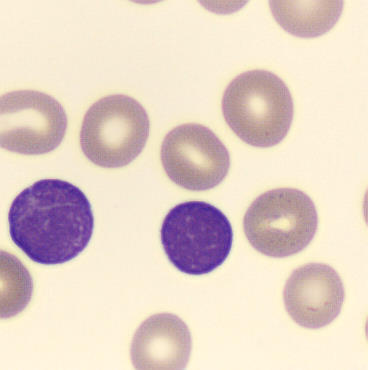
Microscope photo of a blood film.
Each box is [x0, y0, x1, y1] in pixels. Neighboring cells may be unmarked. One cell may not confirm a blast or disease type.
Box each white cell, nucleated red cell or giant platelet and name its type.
Follicular lymphoma cell: [4, 176, 95, 264]
Follicular lymphoma cell: [157, 198, 234, 276]